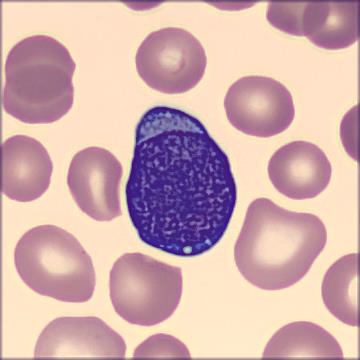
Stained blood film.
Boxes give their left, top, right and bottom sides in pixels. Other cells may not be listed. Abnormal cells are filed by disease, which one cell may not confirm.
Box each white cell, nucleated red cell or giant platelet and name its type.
Lymphoblast: left=124, top=105, right=239, bottom=259